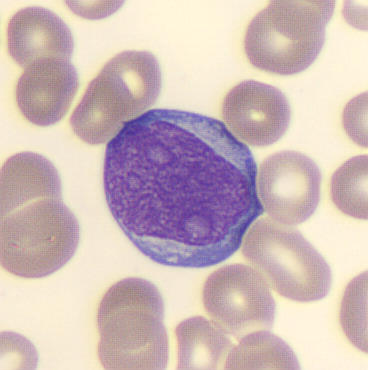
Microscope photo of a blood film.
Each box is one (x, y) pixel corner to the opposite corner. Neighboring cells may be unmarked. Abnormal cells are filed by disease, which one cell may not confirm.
Undifferentiated blast: (97, 105) to (265, 271)